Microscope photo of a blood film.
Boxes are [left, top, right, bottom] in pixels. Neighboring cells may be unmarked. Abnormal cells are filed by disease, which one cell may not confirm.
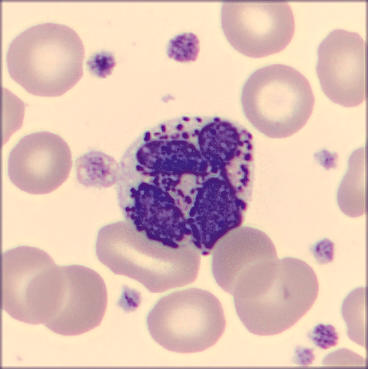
Basophil: [116, 114, 256, 259]